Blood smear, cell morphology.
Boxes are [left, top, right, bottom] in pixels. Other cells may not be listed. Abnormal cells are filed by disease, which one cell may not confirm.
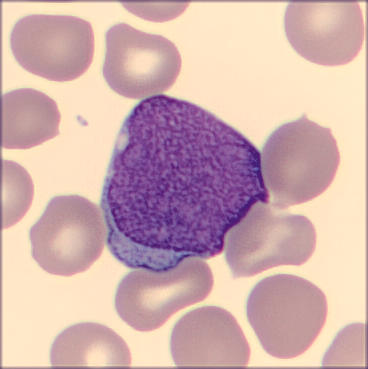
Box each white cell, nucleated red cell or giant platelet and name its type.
Myeloblast: [97, 92, 266, 274]